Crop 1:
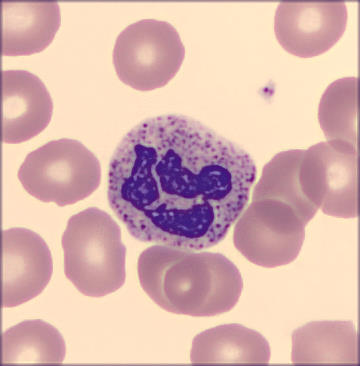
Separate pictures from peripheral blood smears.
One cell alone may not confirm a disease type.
Neutrophil.
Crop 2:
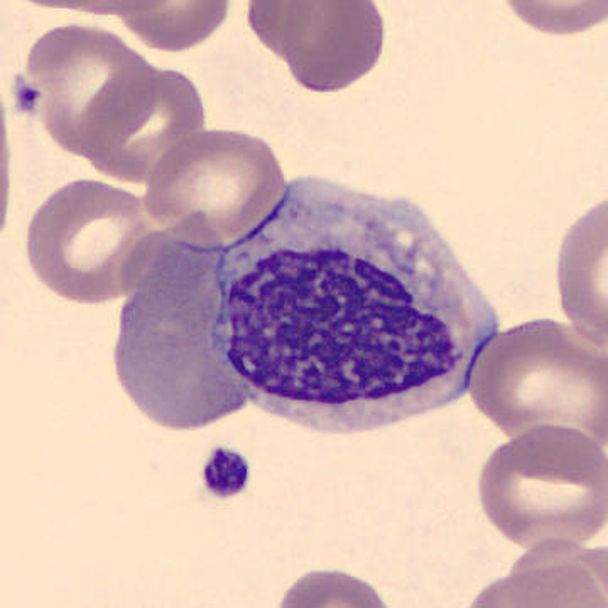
Myelocyte.
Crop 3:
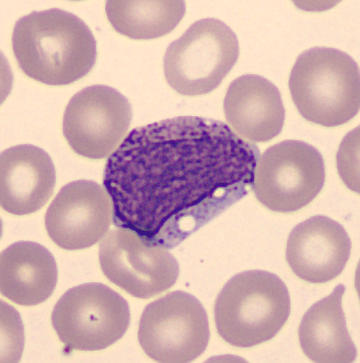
Myelocyte.